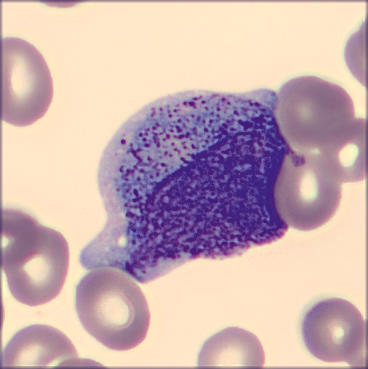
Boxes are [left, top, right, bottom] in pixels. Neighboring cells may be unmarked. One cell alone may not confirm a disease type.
Stained blood film.
[91, 85, 290, 280]: promyelocyte